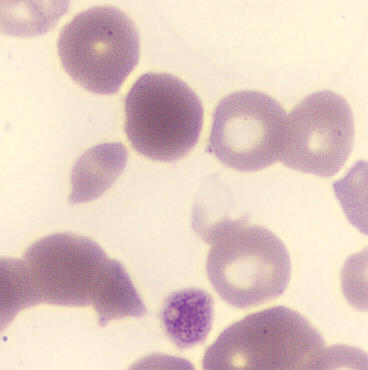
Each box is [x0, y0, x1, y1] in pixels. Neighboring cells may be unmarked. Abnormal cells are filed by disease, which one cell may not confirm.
Microscope photo of a blood film.
[146, 279, 221, 349]: giant platelet